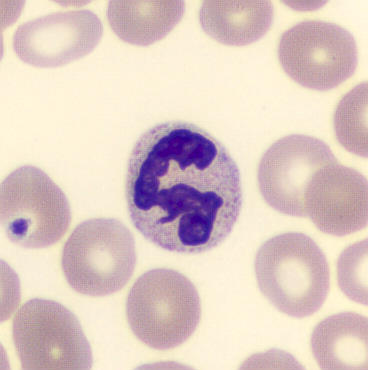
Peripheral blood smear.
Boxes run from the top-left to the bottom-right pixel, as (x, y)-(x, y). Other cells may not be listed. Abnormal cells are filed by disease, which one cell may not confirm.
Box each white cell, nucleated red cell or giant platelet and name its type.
Neutrophil: (125, 119)-(244, 256)